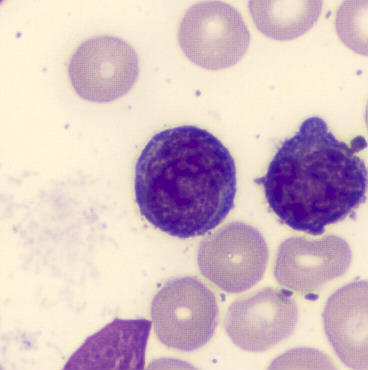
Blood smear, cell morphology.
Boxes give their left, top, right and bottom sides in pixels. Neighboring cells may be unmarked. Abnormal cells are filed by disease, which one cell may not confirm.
Lymphoblast: left=131, top=121, right=239, bottom=240
Lymphoblast: left=260, top=115, right=365, bottom=234